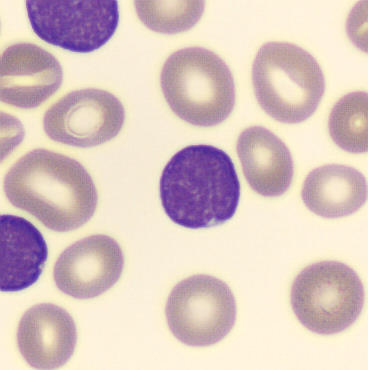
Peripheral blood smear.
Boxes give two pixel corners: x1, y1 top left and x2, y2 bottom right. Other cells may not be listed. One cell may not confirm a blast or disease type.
Follicular lymphoma cell: x1=156 y1=141 x2=241 y2=231